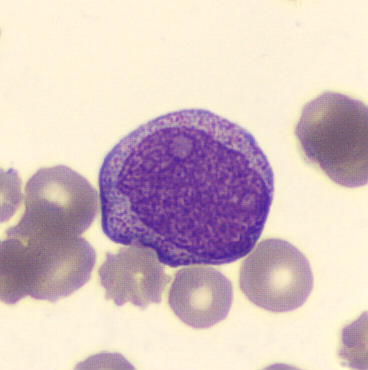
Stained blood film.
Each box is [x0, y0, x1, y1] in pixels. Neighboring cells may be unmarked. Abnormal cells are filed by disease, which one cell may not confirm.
Acute promyelocytic leukemia (AML-M3) cell: [95, 105, 277, 268]